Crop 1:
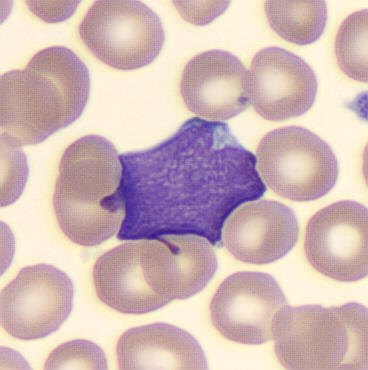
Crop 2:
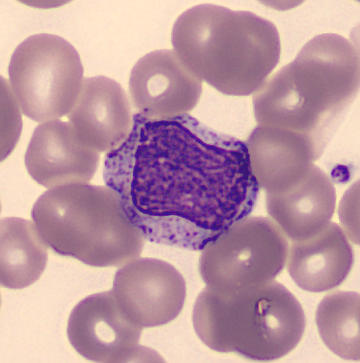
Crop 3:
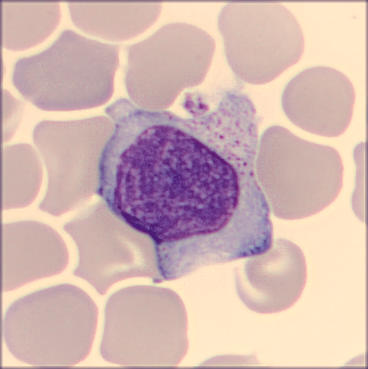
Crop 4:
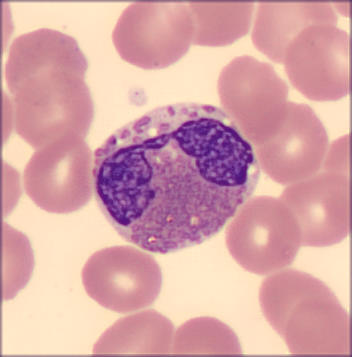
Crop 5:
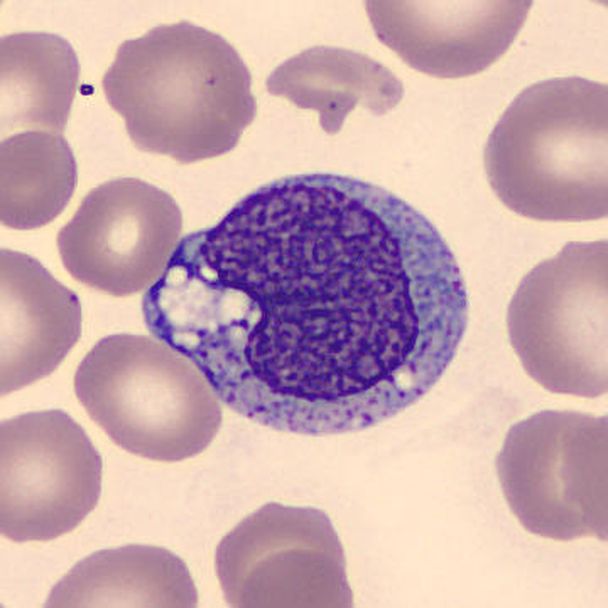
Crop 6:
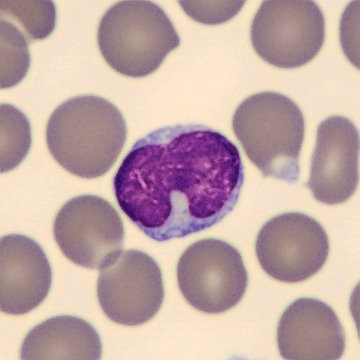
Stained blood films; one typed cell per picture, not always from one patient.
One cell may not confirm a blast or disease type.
Crop 1: mantle cell lymphoma cell
Crop 2: myelocyte
Crop 3: large granular lymphocyte
Crop 4: eosinophil
Crop 5: myeloblast
Crop 6: follicular lymphoma cell